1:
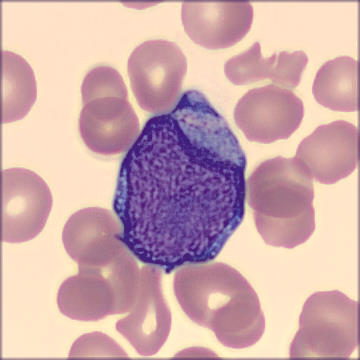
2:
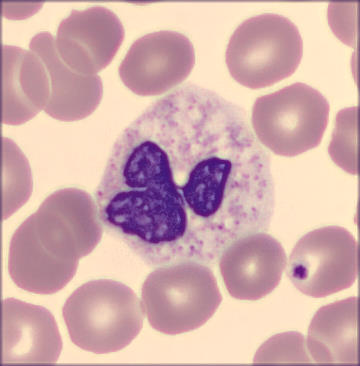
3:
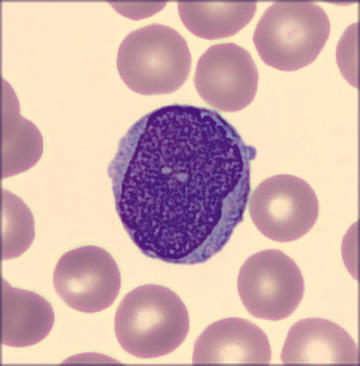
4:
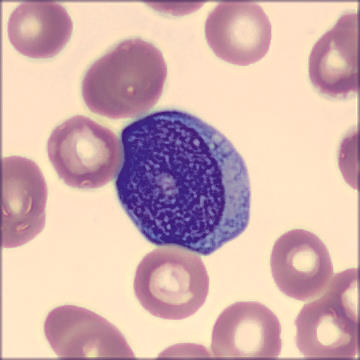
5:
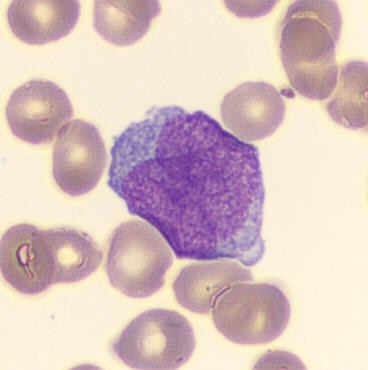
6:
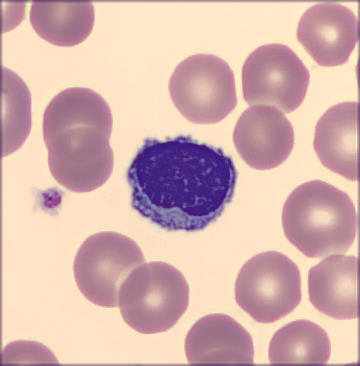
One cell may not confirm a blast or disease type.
Stained blood films; one typed cell per picture, not always from one patient.
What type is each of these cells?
1: lymphoblast
2: neutrophil
3: acute promyelocytic leukemia (AML-M3) cell
4: undifferentiated blast
5: acute promyelocytic leukemia (AML-M3) cell
6: lymphocyte